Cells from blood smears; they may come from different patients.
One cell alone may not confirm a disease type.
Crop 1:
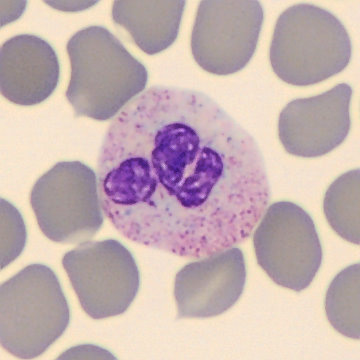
Neutrophil.
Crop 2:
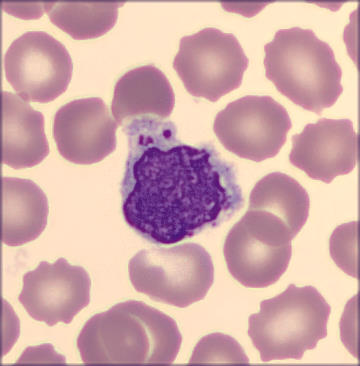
Large granular lymphocyte.
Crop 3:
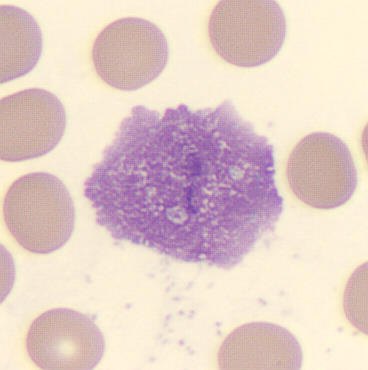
Lysed cell.